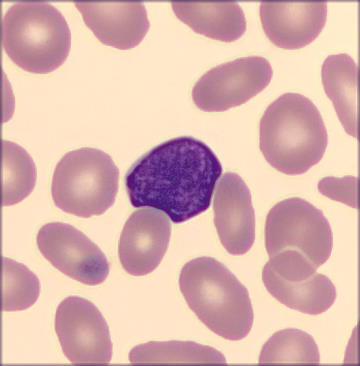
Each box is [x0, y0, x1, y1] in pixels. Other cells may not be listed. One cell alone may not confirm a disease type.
Blood smear, cell morphology.
Lymphoblast: [123, 133, 222, 223]